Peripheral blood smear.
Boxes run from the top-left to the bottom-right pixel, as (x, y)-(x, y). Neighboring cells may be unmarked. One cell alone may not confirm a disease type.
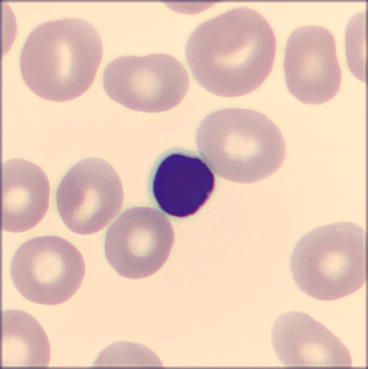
Erythroblast: (149, 150)-(215, 218)